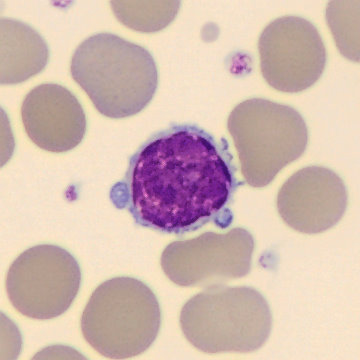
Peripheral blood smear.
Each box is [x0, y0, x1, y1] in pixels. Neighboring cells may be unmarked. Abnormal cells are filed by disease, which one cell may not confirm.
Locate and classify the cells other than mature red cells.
Chronic lymphocytic leukemia cell: [122, 121, 236, 237]